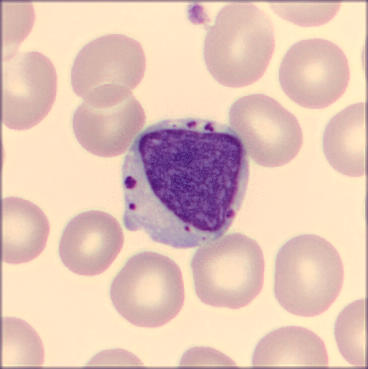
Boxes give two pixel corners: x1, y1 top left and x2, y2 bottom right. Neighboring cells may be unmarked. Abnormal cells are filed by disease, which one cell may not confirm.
Stained blood film.
Large granular lymphocyte: x1=120 y1=115 x2=249 y2=249